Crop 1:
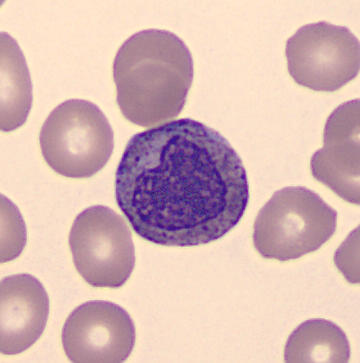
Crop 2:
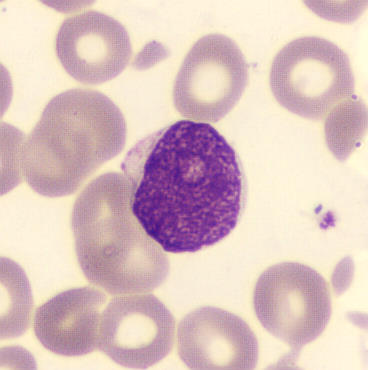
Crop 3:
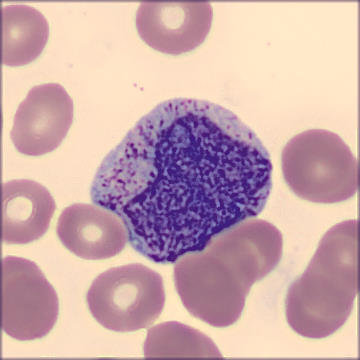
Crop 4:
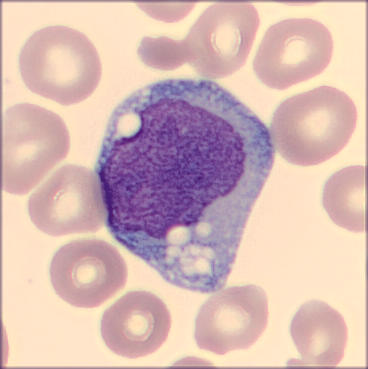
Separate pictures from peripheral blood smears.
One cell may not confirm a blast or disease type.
Crop 1: metamyelocyte
Crop 2: myeloblast
Crop 3: acute promyelocytic leukemia (AML-M3) cell
Crop 4: monoblast